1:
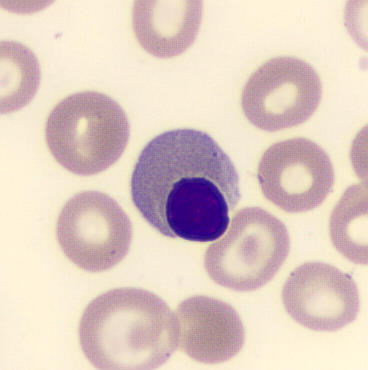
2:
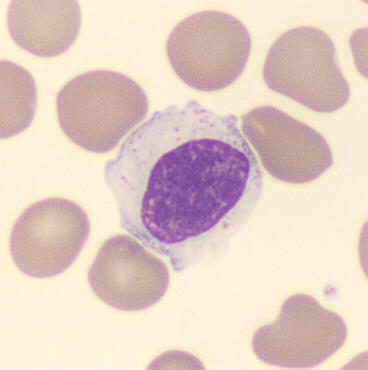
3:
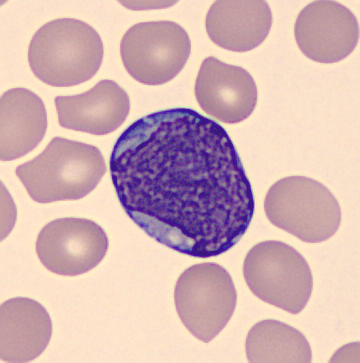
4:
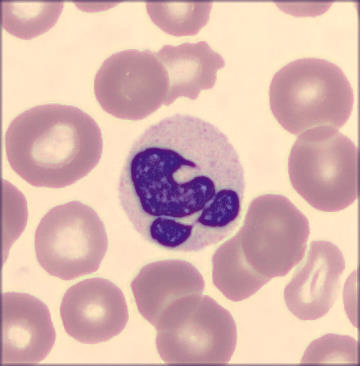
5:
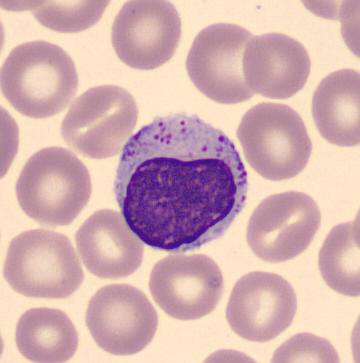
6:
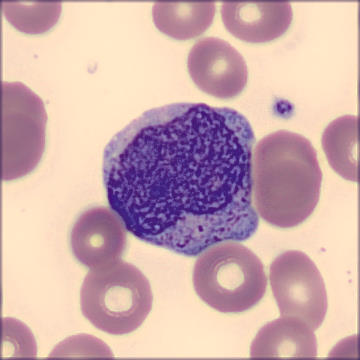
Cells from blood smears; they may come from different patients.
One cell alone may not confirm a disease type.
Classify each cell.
1: erythroblast
2: large granular lymphocyte
3: lymphoblast
4: neutrophil
5: large granular lymphocyte
6: acute promyelocytic leukemia (AML-M3) cell